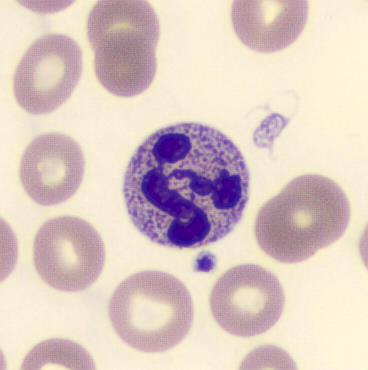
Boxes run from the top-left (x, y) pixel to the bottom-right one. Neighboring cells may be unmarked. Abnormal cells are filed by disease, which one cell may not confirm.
Peripheral blood smear.
Neutrophil: (121, 118) to (252, 251)